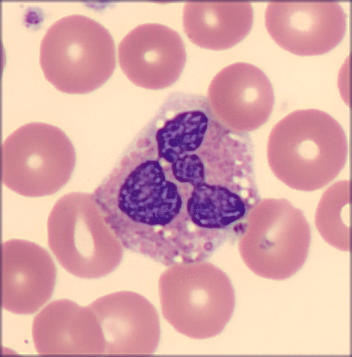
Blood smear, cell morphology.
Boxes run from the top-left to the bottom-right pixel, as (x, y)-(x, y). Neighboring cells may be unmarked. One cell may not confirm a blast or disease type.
(93, 91)-(261, 269): eosinophil